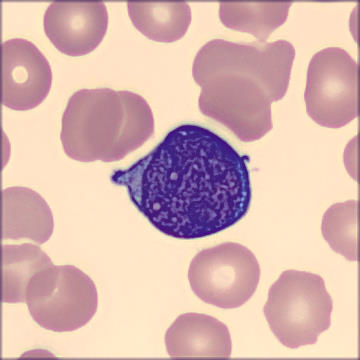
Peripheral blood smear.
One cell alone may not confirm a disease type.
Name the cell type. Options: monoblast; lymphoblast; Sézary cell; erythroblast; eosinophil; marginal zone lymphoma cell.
Lymphoblast.